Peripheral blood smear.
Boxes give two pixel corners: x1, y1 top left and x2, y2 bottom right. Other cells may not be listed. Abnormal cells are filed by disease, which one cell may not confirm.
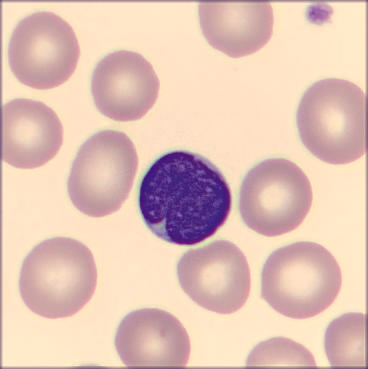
Follicular lymphoma cell: x1=135 y1=146 x2=232 y2=247